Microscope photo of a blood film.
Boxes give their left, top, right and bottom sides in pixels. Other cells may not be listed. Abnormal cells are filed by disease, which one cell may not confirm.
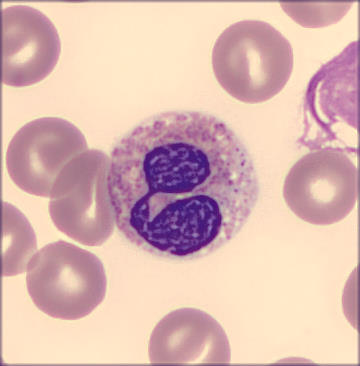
left=106, top=108, right=259, bottom=262: eosinophil
left=303, top=38, right=356, bottom=150: eosinophil